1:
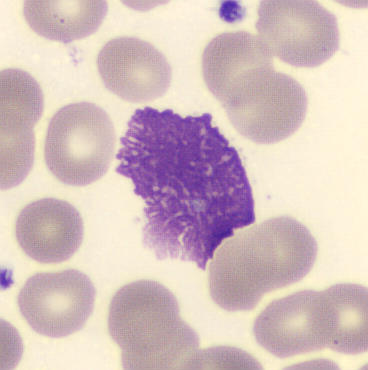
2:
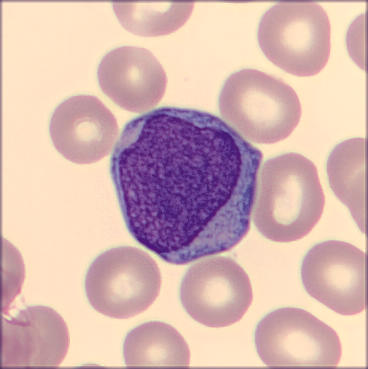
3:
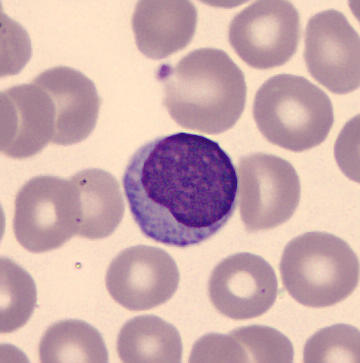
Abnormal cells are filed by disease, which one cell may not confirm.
Stained blood films; one typed cell per picture, not always from one patient.
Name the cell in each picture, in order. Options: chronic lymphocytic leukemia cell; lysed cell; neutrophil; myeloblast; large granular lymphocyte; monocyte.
1: lysed cell
2: myeloblast
3: large granular lymphocyte